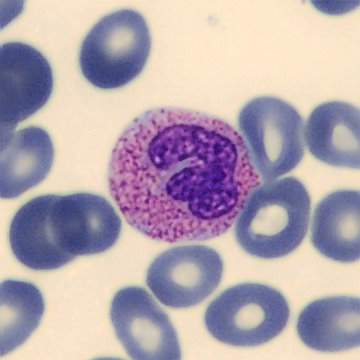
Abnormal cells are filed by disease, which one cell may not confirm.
Microscope photo of a blood film.
Cell type: neutrophil.